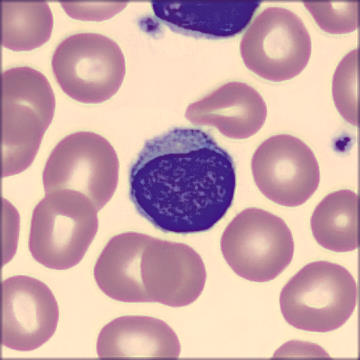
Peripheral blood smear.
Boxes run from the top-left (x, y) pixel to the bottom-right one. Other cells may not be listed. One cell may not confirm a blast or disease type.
Chronic lymphocytic leukemia cell: (127, 125) to (237, 235)